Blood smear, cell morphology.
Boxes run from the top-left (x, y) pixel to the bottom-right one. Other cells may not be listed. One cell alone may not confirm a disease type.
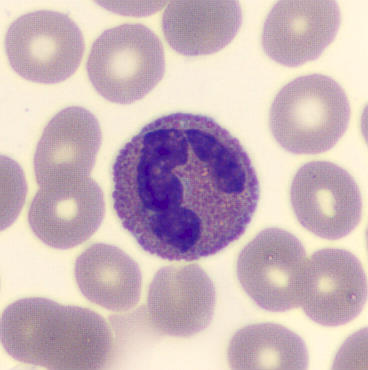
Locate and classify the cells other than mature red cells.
Eosinophil: (109, 109) to (262, 262)